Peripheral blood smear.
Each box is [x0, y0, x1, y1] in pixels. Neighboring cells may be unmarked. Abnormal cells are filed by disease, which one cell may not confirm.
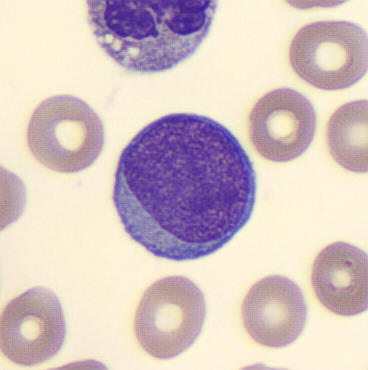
Myeloblast: [110, 110, 260, 263]